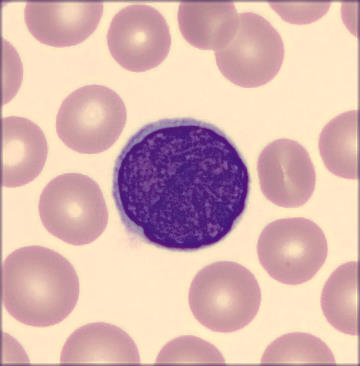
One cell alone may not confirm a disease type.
Peripheral blood smear.
The cell is a Sézary cell.